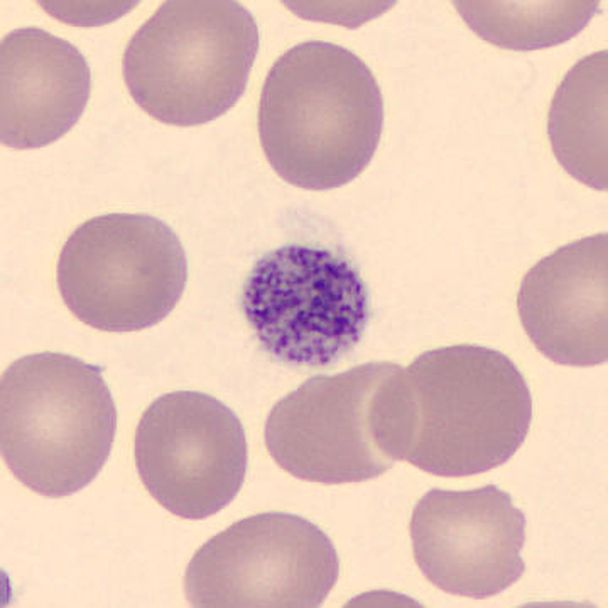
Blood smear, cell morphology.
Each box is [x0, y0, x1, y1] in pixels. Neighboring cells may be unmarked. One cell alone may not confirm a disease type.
[239, 202, 371, 368]: giant platelet